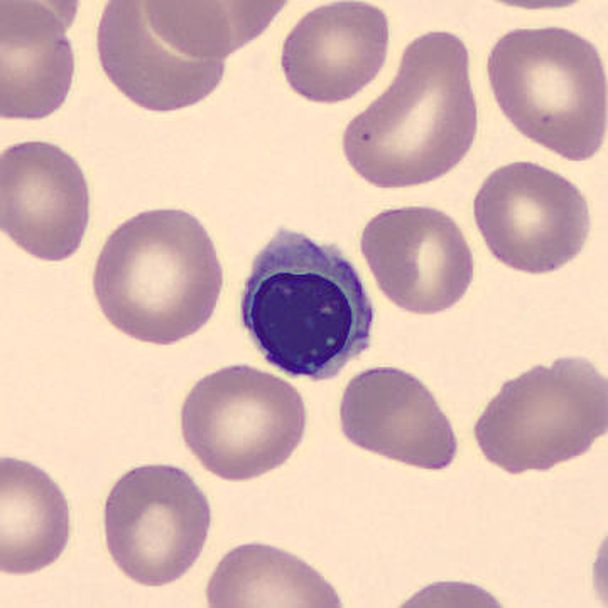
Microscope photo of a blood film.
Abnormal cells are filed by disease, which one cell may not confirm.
Cell type: erythroblast.